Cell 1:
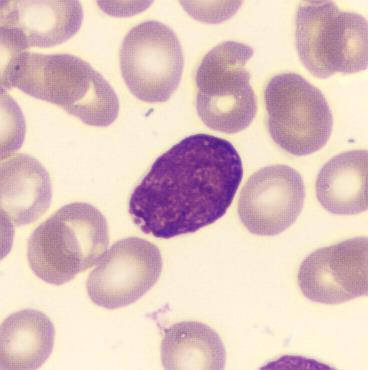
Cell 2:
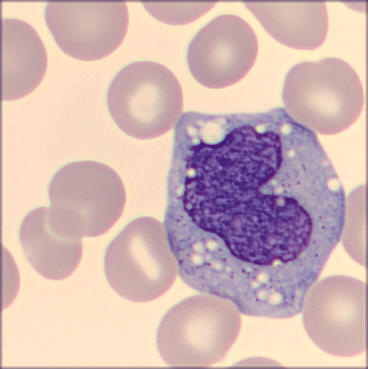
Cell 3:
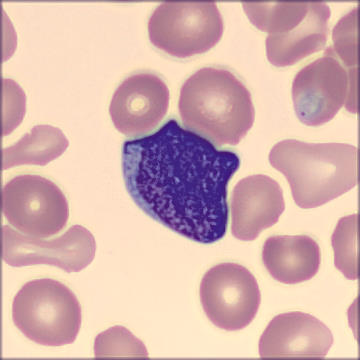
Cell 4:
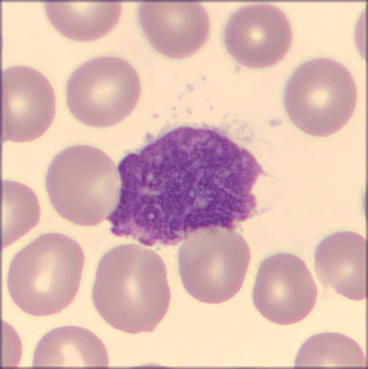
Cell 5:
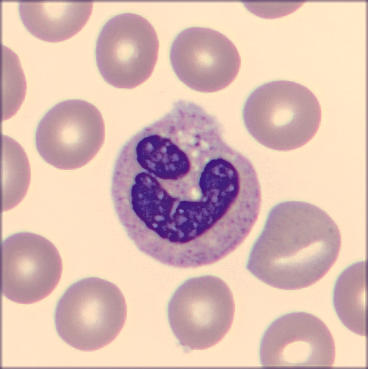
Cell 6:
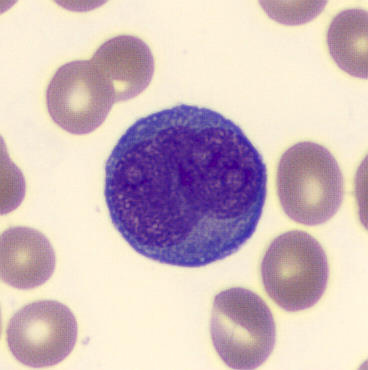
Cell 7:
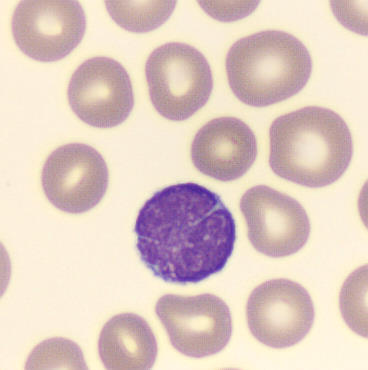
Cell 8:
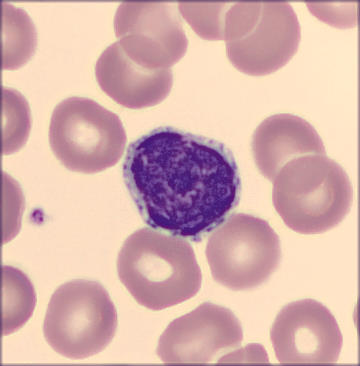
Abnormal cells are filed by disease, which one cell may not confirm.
Cells from blood smears; they may come from different patients.
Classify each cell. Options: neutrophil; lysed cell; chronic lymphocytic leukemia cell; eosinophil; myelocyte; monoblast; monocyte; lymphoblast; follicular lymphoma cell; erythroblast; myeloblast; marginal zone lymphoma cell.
Cell 1: lymphoblast
Cell 2: monocyte
Cell 3: lymphoblast
Cell 4: lysed cell
Cell 5: neutrophil
Cell 6: monoblast
Cell 7: follicular lymphoma cell
Cell 8: chronic lymphocytic leukemia cell